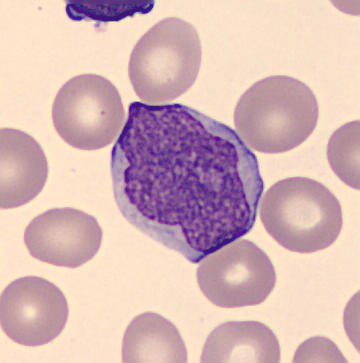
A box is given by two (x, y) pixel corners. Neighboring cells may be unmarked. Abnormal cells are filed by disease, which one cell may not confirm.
Blood smear, cell morphology.
Mantle cell lymphoma cell: (108, 100)-(262, 263)